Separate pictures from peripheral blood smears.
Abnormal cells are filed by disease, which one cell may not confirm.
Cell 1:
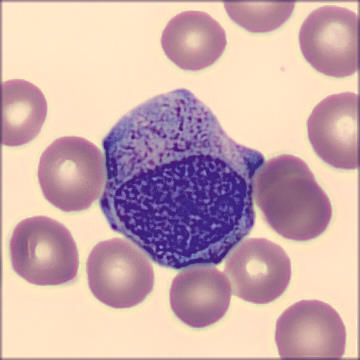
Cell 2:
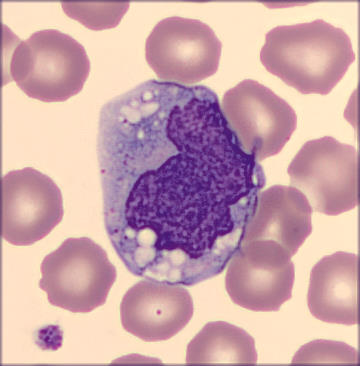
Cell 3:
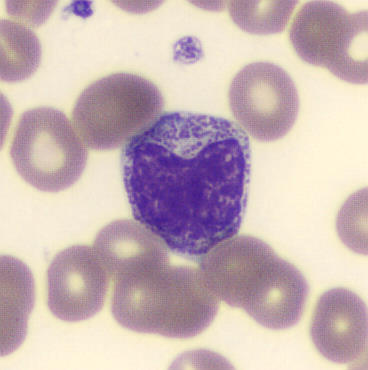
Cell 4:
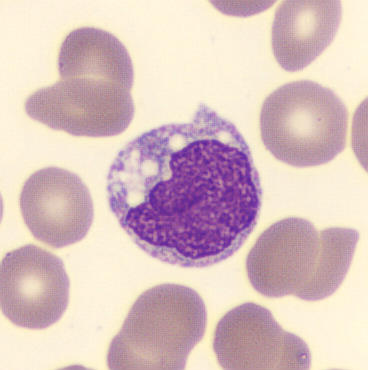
Cell 1: acute promyelocytic leukemia (AML-M3) cell
Cell 2: monocyte
Cell 3: myelocyte
Cell 4: monocyte